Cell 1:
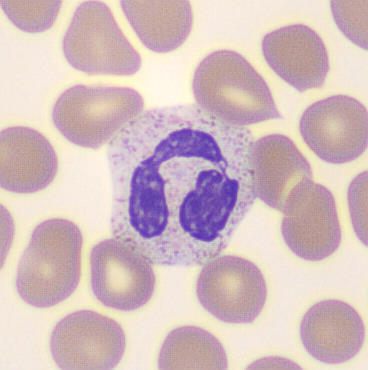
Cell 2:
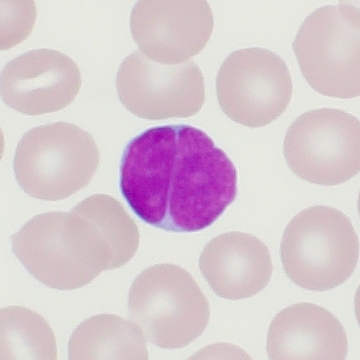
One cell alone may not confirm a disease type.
Separate pictures from peripheral blood smears.
Cell 1: neutrophil
Cell 2: follicular lymphoma cell